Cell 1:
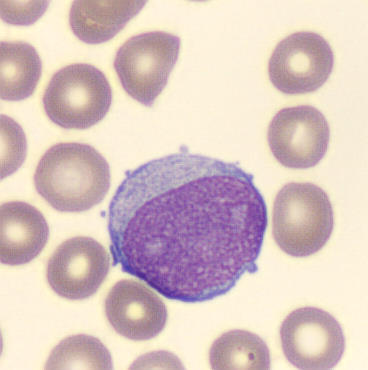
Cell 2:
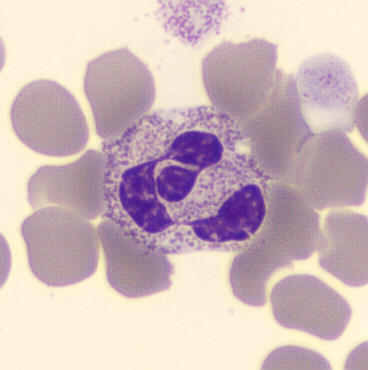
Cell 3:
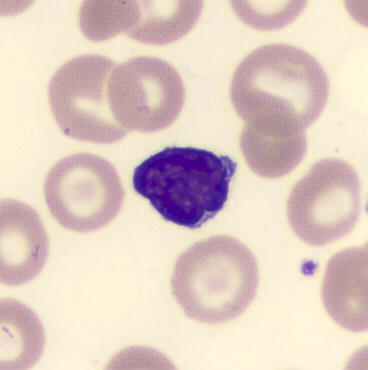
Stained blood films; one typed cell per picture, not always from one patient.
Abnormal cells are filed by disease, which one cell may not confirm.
Cell 1: undifferentiated blast
Cell 2: neutrophil
Cell 3: lymphocyte